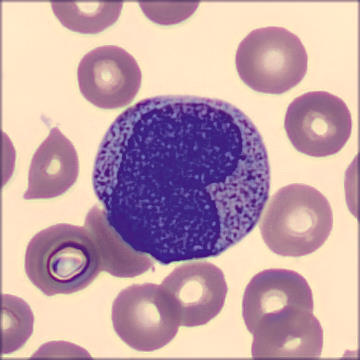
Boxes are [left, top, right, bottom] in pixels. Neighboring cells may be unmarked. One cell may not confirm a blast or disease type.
Stained blood film.
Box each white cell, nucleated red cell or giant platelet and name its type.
Acute promyelocytic leukemia (AML-M3) cell: [89, 91, 273, 264]